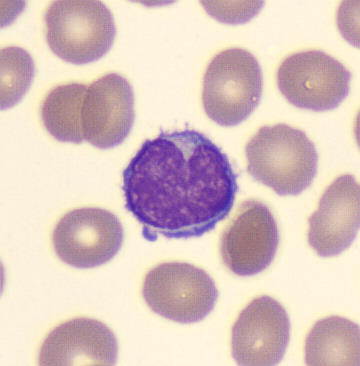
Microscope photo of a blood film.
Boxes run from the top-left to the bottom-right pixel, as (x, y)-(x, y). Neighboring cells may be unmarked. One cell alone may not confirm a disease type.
Lymphocyte: (123, 123)-(241, 240)